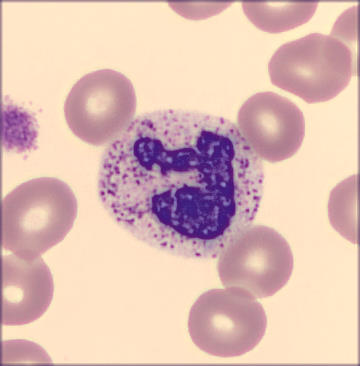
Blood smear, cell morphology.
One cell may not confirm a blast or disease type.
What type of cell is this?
The cell is a neutrophil.